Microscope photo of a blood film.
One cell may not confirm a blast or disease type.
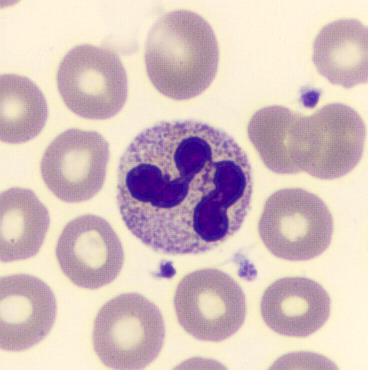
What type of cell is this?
The cell is a neutrophil.